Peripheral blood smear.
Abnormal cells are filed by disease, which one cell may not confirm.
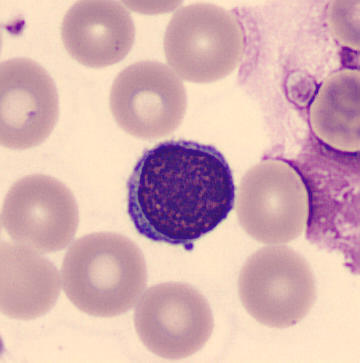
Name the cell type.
The cell is a chronic lymphocytic leukemia cell.